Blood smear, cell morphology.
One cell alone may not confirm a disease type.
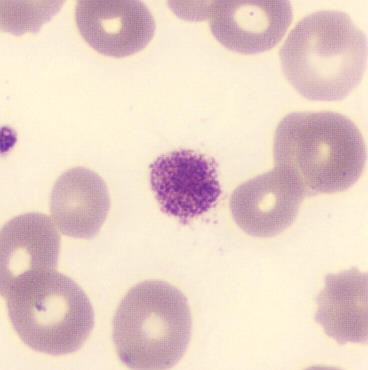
The cell is a giant platelet.